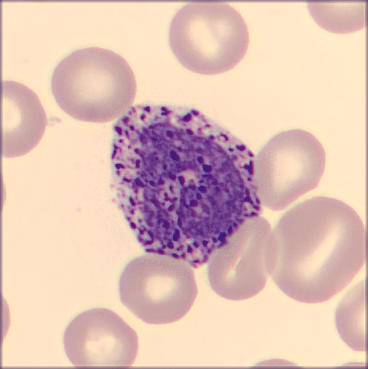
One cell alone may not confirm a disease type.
Peripheral blood smear.
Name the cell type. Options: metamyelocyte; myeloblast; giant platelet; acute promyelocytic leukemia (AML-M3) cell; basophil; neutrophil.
Basophil.